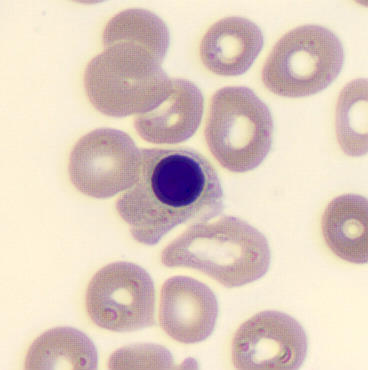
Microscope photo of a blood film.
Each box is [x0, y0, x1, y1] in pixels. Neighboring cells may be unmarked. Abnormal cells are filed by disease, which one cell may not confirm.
Erythroblast: [116, 146, 224, 246]